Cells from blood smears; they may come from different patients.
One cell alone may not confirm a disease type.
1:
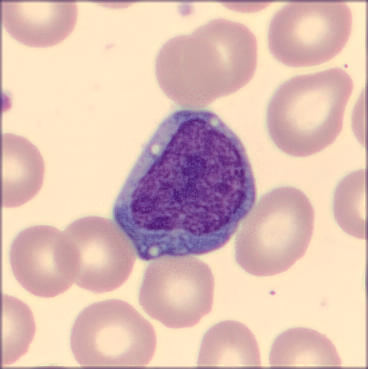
Hyperbasophilic/activated lymphocyte.
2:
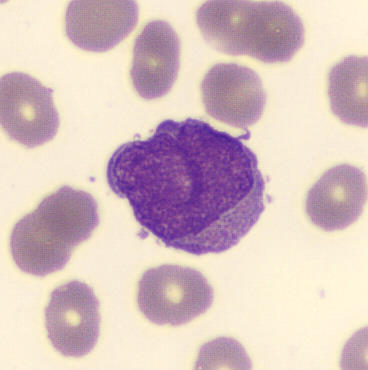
Acute promyelocytic leukemia (AML-M3) cell.
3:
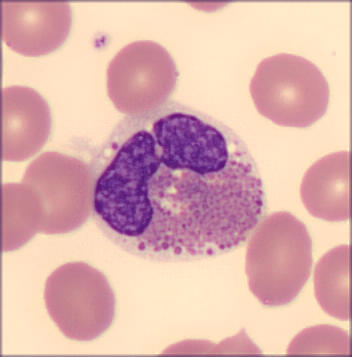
Eosinophil.